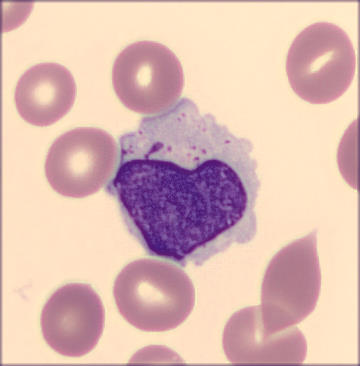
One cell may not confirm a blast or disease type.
Peripheral blood smear.
Large granular lymphocyte.